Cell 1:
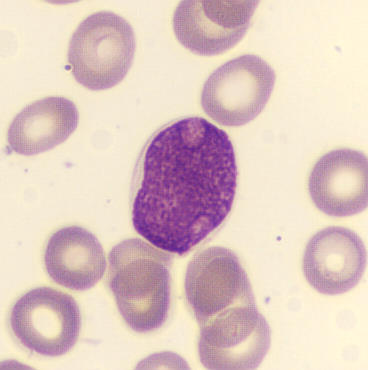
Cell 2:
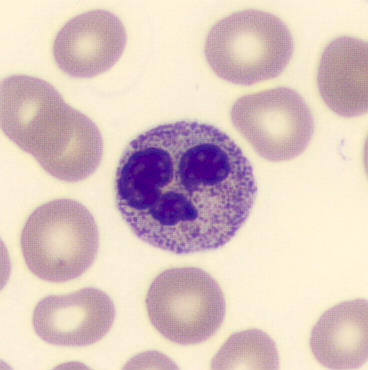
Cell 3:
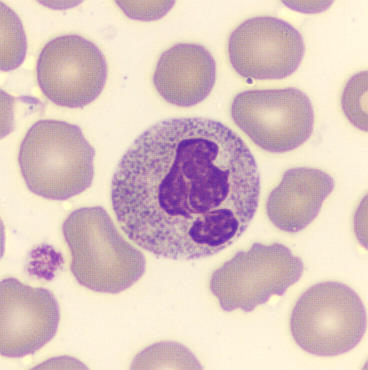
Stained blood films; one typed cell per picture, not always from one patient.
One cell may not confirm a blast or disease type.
Cell 1: lymphoblast
Cell 2: neutrophil
Cell 3: neutrophil